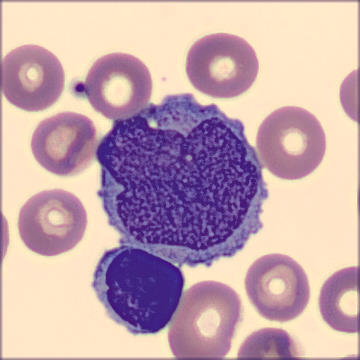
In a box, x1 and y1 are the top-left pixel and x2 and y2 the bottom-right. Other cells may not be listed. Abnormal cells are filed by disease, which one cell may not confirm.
Blood smear, cell morphology.
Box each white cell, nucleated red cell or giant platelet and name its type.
Acute promyelocytic leukemia (AML-M3) cell: x1=93 y1=93 x2=269 y2=270
Lymphocyte: x1=93 y1=256 x2=181 y2=337